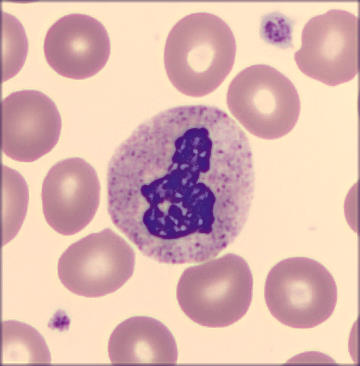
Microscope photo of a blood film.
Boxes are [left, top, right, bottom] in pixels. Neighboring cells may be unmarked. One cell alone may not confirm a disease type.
Neutrophil: [105, 104, 255, 266]